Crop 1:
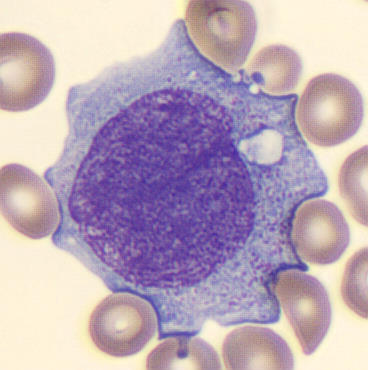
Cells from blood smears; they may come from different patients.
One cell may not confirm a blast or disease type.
Monoblast.
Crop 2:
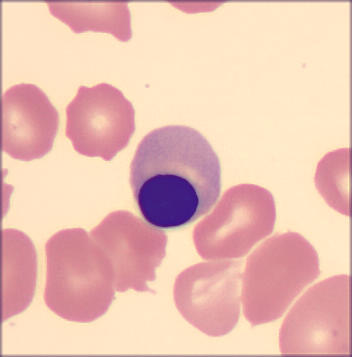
Erythroblast.